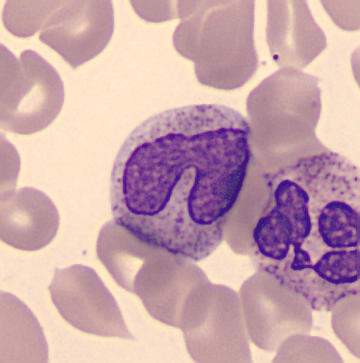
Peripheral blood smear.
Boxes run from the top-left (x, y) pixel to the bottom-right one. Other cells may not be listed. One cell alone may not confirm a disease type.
Metamyelocyte: (108, 103) to (256, 264)